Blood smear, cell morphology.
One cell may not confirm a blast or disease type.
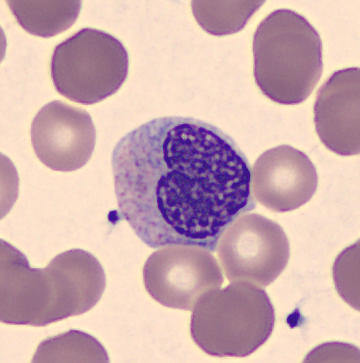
The cell is a metamyelocyte.